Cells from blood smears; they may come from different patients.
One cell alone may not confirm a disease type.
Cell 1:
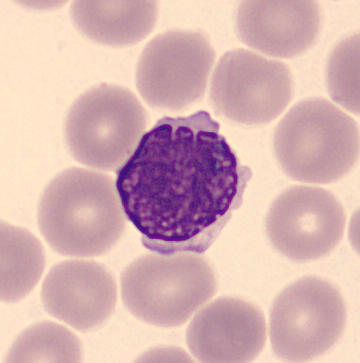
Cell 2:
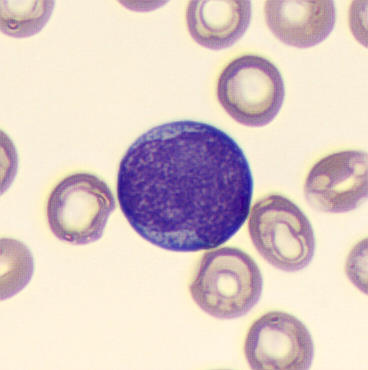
Cell 1: Sézary cell
Cell 2: acute promyelocytic leukemia (AML-M3) cell